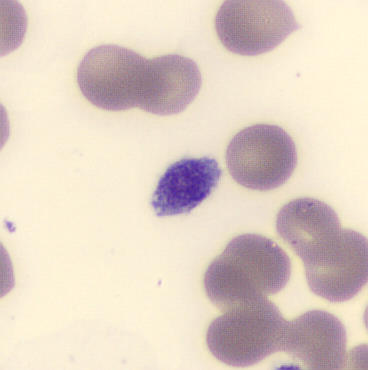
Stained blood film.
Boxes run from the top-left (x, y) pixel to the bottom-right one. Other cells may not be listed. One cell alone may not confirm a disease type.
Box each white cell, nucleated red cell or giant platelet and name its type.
Giant platelet: (146, 153) to (225, 220)